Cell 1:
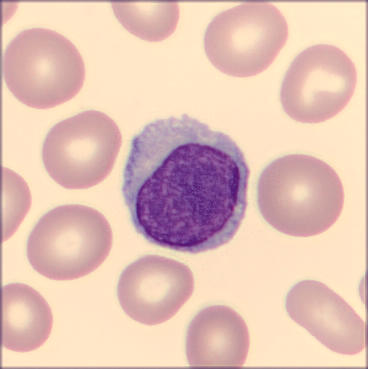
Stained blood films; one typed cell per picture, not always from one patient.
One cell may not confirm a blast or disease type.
Lymphocyte.
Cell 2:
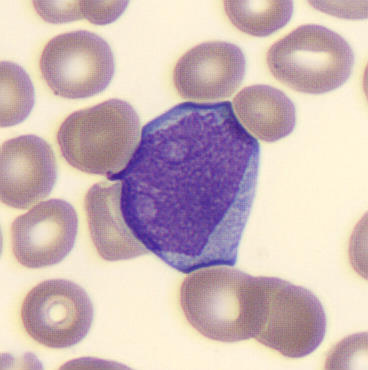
Myeloblast.